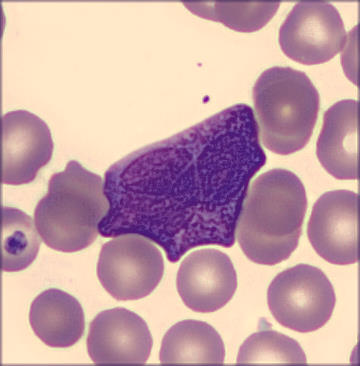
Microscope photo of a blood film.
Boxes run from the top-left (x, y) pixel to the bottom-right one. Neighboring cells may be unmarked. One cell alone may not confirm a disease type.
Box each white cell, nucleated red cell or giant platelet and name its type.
Acute promyelocytic leukemia (AML-M3) cell: (96, 108) to (265, 263)